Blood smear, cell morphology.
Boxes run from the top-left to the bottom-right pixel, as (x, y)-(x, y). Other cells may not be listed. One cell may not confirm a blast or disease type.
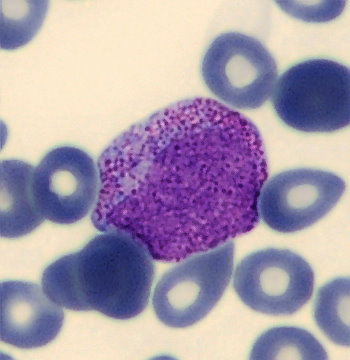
Promyelocyte: (92, 95)-(270, 263)